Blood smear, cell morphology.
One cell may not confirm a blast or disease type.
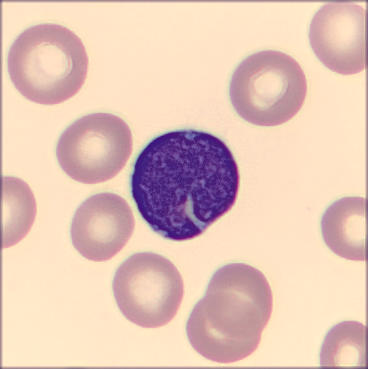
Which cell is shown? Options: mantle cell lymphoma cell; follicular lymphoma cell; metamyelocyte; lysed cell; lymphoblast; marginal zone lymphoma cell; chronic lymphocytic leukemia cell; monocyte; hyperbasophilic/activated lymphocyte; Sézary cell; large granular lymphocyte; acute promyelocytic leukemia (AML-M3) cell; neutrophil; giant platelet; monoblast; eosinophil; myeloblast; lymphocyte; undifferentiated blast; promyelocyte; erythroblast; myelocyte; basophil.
This is a lymphoblast.